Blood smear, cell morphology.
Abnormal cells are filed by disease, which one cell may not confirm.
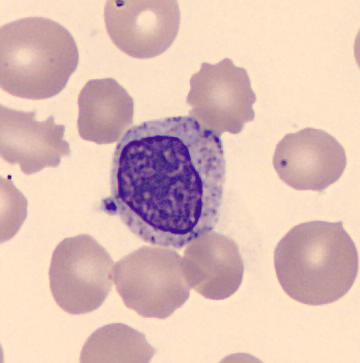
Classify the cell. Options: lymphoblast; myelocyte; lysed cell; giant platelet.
Myelocyte.